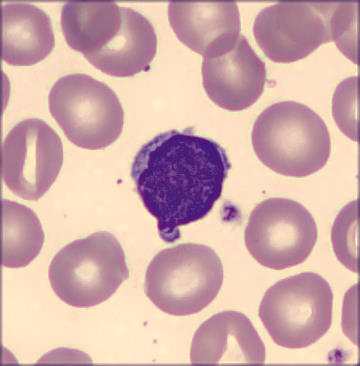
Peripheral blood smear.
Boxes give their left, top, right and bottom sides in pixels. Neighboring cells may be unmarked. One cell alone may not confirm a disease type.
Sézary cell: left=130, top=126, right=231, bottom=237